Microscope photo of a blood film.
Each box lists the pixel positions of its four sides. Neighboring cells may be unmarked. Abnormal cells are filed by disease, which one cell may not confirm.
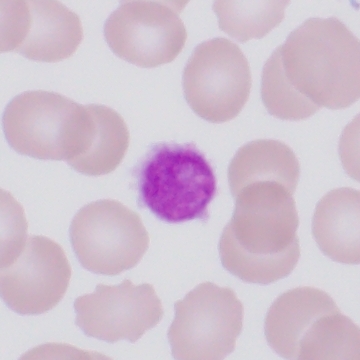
Giant platelet: left=135, top=137, right=220, bottom=224